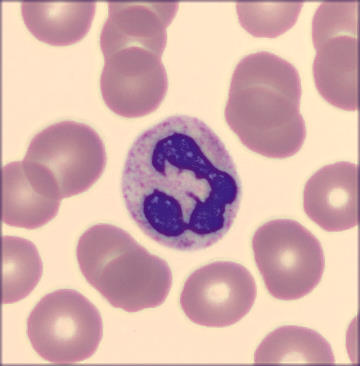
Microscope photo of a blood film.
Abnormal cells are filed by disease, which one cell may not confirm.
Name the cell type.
Neutrophil.